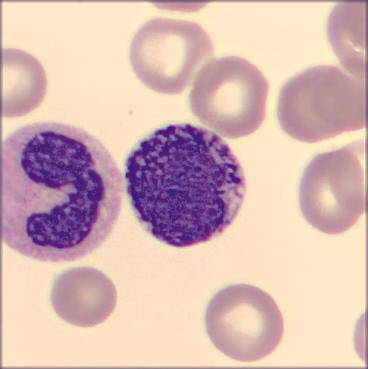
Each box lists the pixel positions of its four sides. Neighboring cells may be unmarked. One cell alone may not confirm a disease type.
Stained blood film.
left=2, top=118, right=123, bottom=265: neutrophil
left=122, top=122, right=247, bottom=248: basophil